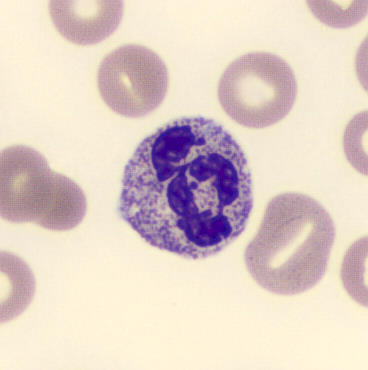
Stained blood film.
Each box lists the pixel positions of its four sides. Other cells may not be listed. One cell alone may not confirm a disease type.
Neutrophil: left=115, top=114, right=258, bottom=263